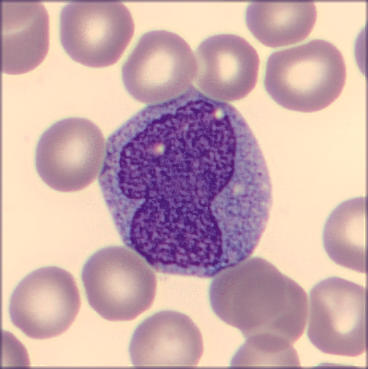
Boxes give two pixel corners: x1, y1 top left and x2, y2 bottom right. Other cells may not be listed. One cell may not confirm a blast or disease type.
Blood smear, cell morphology.
Monocyte: x1=96 y1=85 x2=274 y2=279